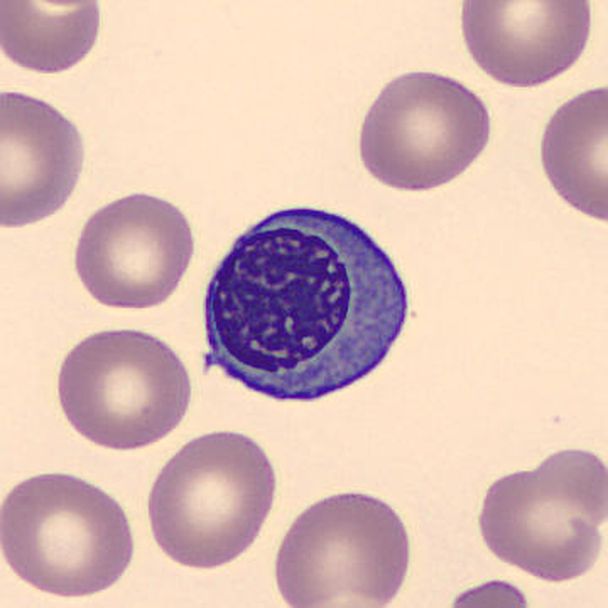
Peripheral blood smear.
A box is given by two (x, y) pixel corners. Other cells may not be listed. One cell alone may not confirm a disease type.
Erythroblast: (201, 203)-(411, 403)